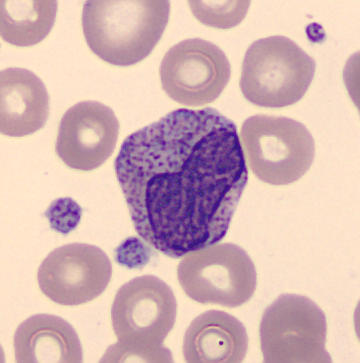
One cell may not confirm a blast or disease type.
Peripheral blood smear.
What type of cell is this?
The cell is a metamyelocyte.